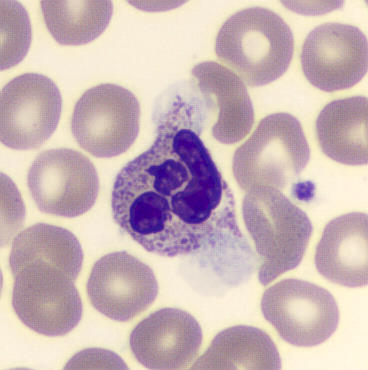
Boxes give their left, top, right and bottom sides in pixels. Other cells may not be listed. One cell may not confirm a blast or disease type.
Blood smear, cell morphology.
Neutrophil: left=110, top=93, right=237, bottom=267